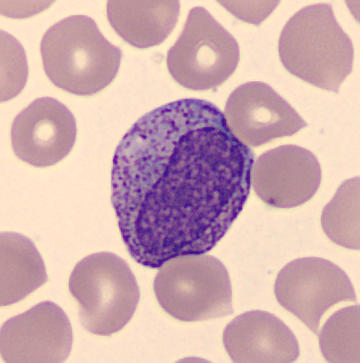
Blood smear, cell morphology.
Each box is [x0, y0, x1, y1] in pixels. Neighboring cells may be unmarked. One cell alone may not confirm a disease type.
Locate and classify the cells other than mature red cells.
Myelocyte: [108, 97, 254, 270]